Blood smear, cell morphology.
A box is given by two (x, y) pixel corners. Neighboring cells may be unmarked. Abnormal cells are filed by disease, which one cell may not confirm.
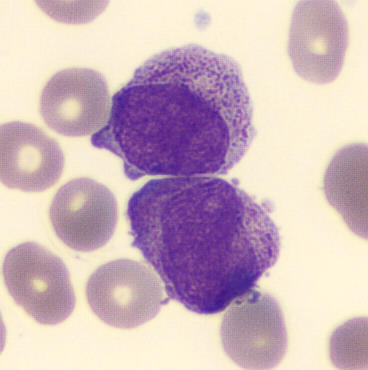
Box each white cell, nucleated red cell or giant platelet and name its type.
Acute promyelocytic leukemia (AML-M3) cell: (92, 43)-(259, 184)
Acute promyelocytic leukemia (AML-M3) cell: (125, 174)-(281, 315)